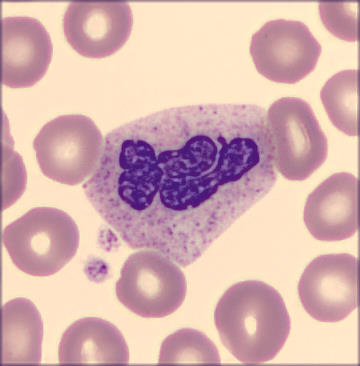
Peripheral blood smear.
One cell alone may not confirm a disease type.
Neutrophil.